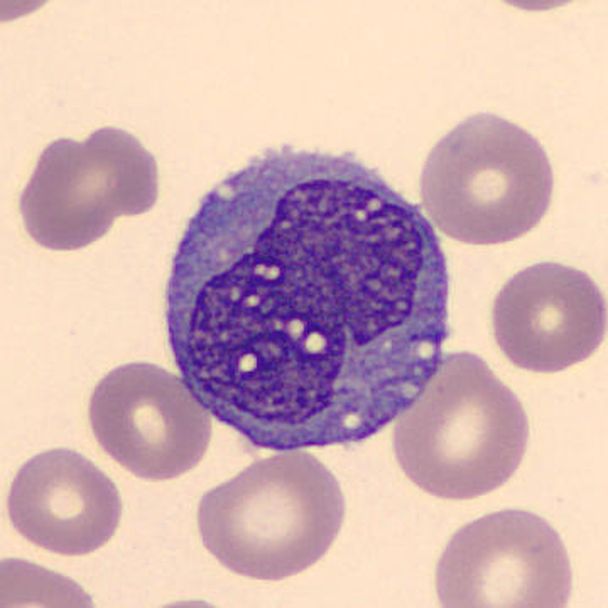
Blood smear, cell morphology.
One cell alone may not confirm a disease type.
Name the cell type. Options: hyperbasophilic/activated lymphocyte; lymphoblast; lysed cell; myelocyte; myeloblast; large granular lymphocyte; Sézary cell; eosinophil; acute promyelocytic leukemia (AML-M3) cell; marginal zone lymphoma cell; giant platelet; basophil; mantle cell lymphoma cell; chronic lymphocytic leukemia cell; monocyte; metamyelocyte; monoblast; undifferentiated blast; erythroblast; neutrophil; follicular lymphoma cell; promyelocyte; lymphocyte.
This is a monoblast.